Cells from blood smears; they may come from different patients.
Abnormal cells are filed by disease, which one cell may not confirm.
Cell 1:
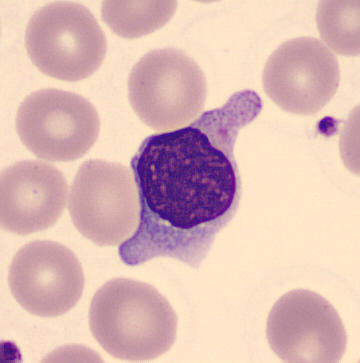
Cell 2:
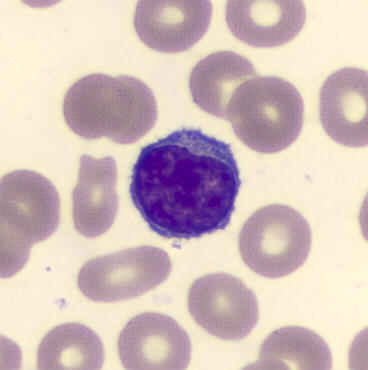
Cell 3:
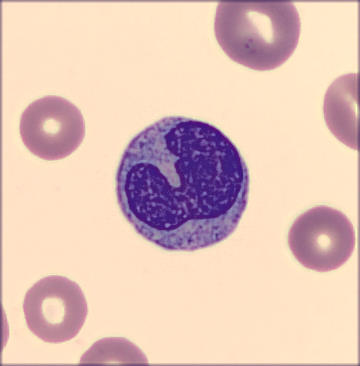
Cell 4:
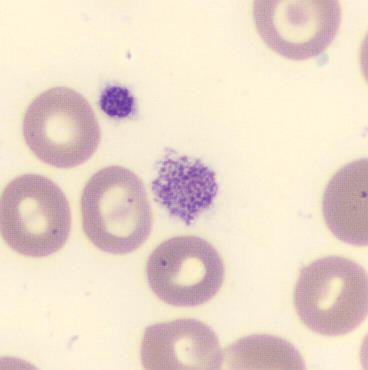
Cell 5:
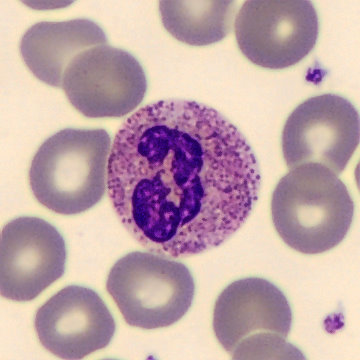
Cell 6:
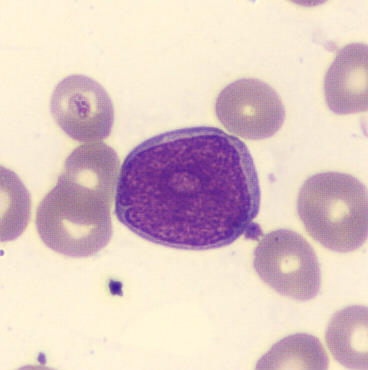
Cell 1: large granular lymphocyte
Cell 2: lymphocyte
Cell 3: monocyte
Cell 4: giant platelet
Cell 5: neutrophil
Cell 6: myeloblast